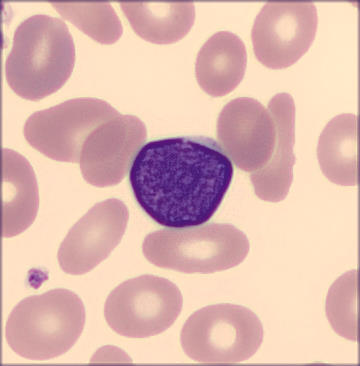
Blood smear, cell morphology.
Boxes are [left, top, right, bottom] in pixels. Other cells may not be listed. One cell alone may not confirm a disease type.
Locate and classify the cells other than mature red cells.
Lymphoblast: [129, 134, 234, 227]